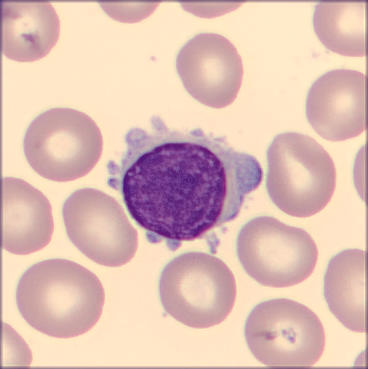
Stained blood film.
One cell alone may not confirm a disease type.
Cell type: lymphocyte.